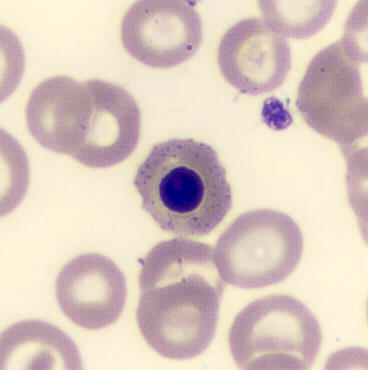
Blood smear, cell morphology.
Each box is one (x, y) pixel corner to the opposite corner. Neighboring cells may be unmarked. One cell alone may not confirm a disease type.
Erythroblast: (134, 136) to (232, 236)